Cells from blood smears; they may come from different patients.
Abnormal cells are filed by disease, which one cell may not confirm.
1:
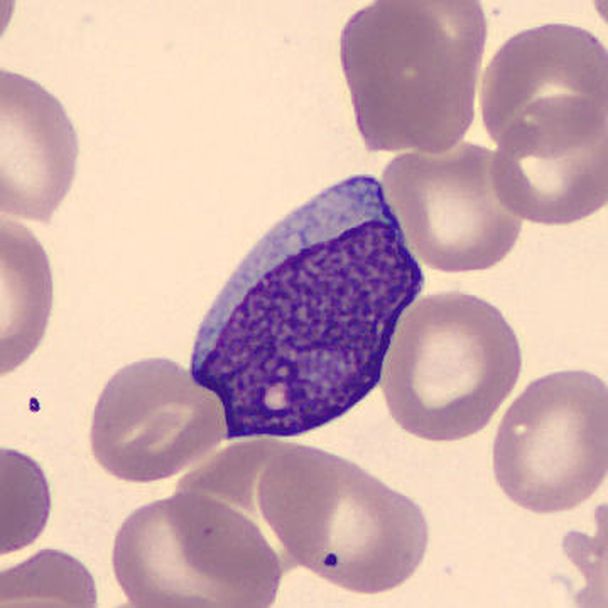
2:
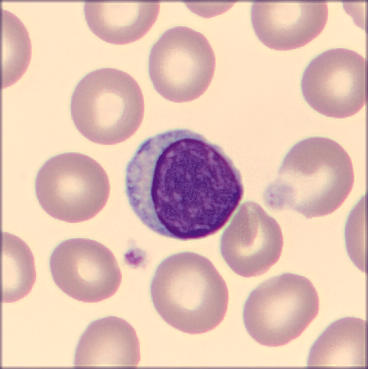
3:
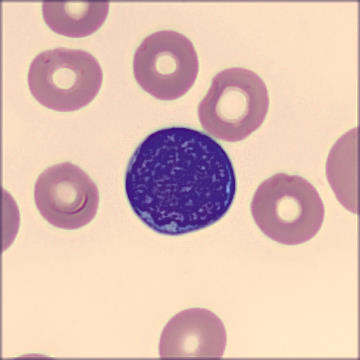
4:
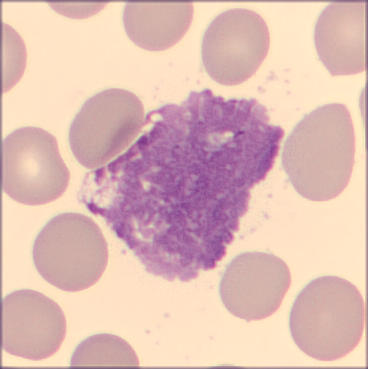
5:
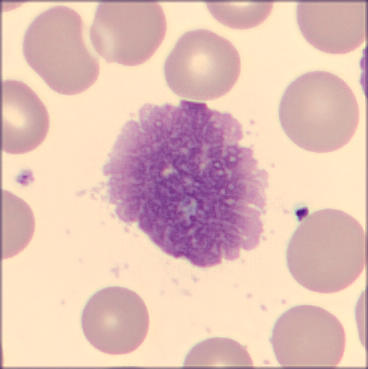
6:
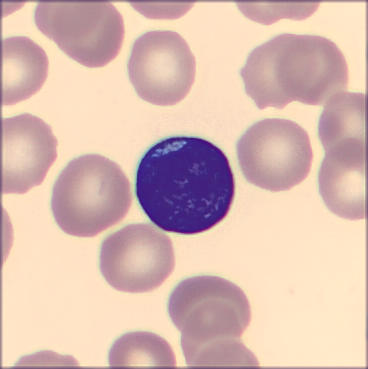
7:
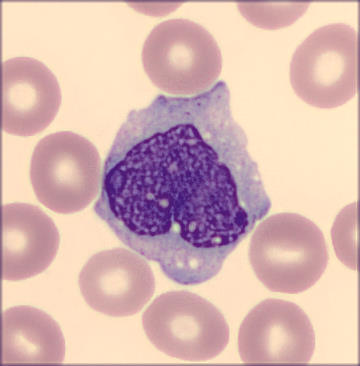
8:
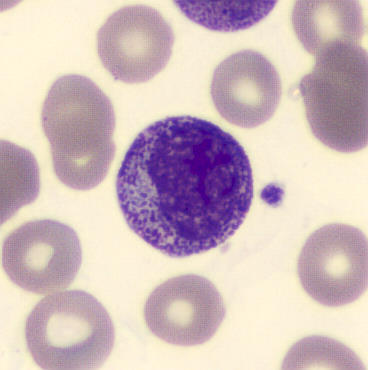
1: myeloblast
2: lymphocyte
3: lymphoblast
4: lysed cell
5: lysed cell
6: lymphoblast
7: monocyte
8: promyelocyte